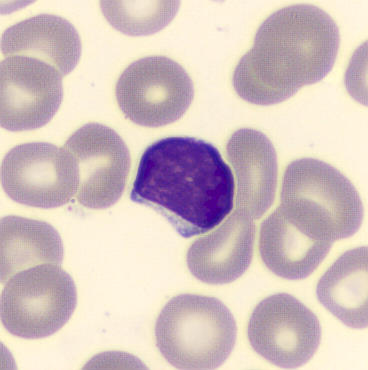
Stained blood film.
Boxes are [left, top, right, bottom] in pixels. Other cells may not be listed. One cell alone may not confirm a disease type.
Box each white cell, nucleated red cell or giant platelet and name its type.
Chronic lymphocytic leukemia cell: [129, 133, 235, 239]